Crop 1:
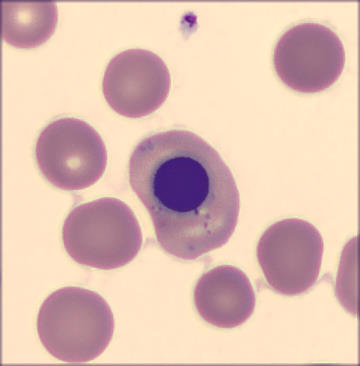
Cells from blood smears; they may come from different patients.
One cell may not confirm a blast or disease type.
Erythroblast.
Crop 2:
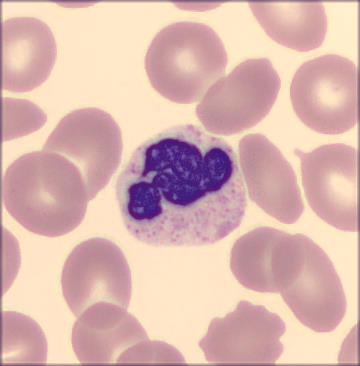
Neutrophil.